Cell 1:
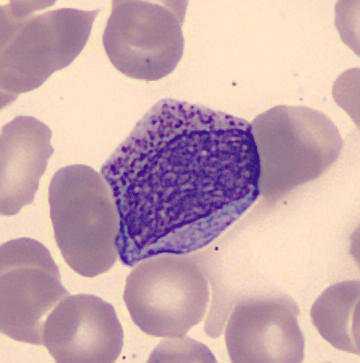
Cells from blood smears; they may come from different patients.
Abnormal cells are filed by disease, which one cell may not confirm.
Promyelocyte.
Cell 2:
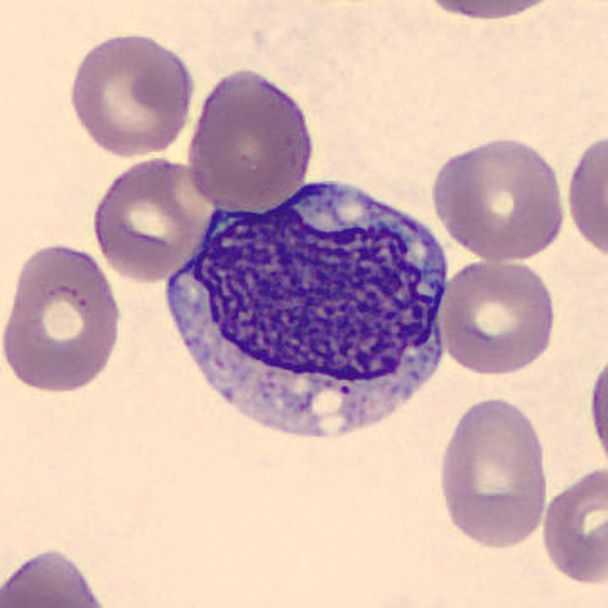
Large granular lymphocyte.
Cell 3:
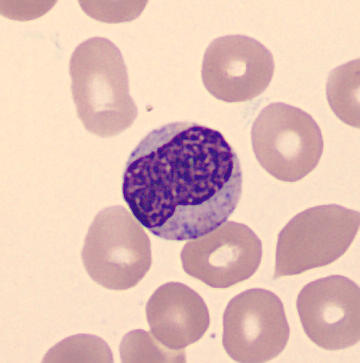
Metamyelocyte.
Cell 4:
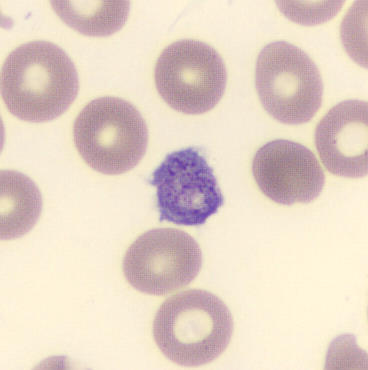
Giant platelet.
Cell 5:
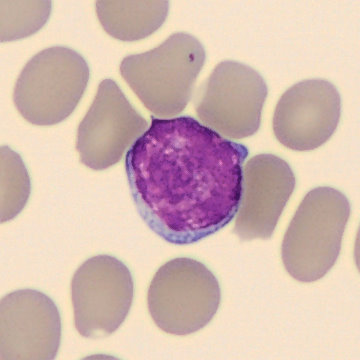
Chronic lymphocytic leukemia cell.
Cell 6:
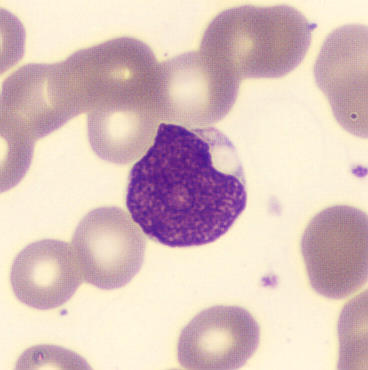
Myeloblast or undifferentiated blast (labeled differently on repeated readings).